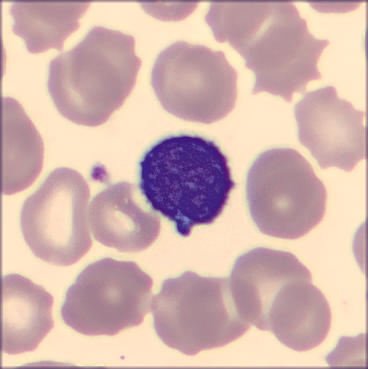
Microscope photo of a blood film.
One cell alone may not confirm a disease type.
Cell type: lymphocyte.